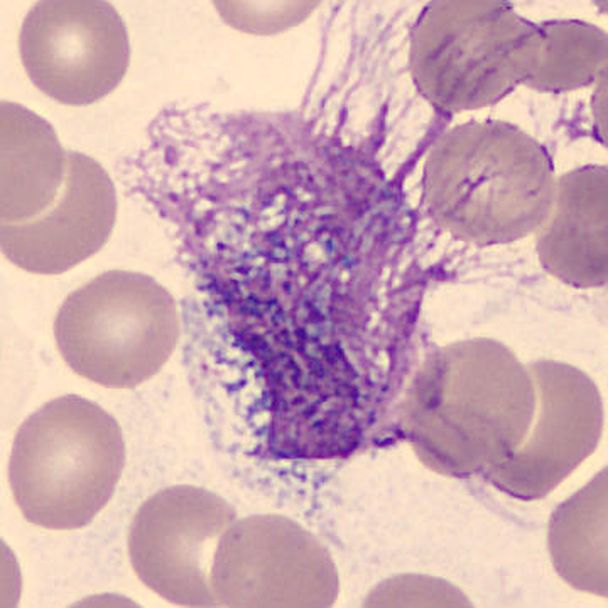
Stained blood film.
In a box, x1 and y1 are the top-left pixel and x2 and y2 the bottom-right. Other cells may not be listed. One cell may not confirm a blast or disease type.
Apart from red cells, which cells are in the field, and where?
Lysed cell: x1=147 y1=114 x2=429 y2=499